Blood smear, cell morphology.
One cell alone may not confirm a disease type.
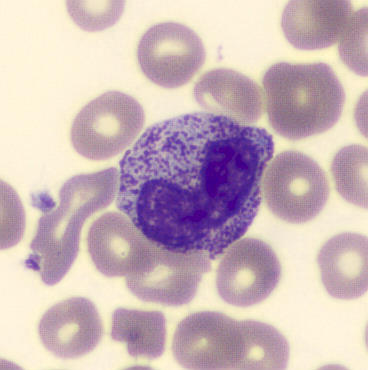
The cell is a metamyelocyte.